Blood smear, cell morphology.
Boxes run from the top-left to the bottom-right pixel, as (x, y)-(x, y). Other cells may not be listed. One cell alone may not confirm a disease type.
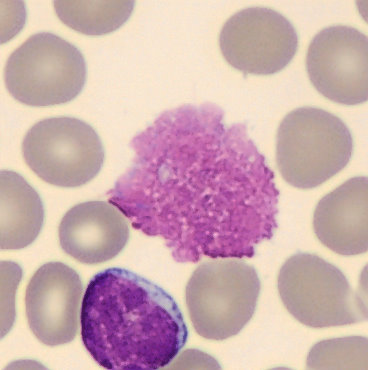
Lysed cell: (109, 102)-(280, 266)